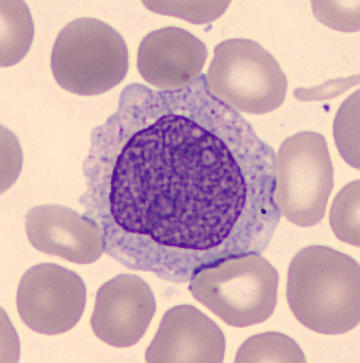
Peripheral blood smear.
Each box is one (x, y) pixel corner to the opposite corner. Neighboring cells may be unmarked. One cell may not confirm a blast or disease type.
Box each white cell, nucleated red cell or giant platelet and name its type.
Monoblast: (80, 75) to (276, 282)